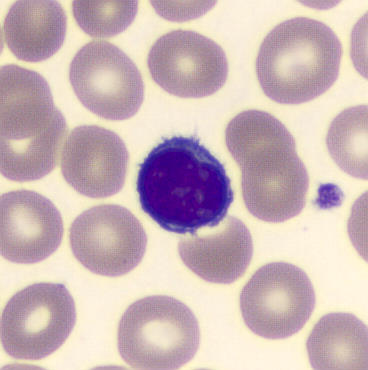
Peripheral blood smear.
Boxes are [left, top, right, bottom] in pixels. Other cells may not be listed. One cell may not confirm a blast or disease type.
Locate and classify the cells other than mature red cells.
Lymphocyte: [134, 132, 233, 234]